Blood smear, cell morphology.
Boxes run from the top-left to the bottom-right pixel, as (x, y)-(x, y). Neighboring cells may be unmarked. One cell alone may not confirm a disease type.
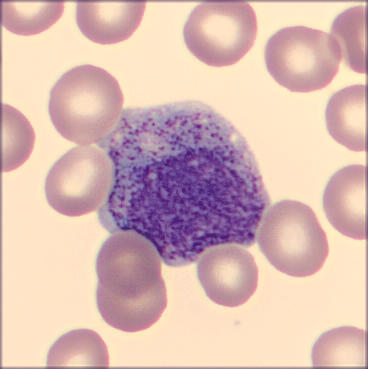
Myelocyte: (96, 98)-(269, 268)